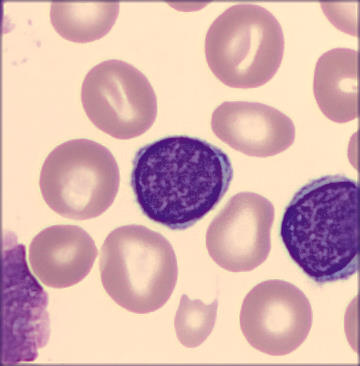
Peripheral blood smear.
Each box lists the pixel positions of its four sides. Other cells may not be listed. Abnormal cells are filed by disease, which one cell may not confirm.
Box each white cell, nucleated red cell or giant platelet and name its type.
Chronic lymphocytic leukemia cell: left=128, top=133, right=233, bottom=229
Chronic lymphocytic leukemia cell: left=277, top=172, right=359, bottom=284